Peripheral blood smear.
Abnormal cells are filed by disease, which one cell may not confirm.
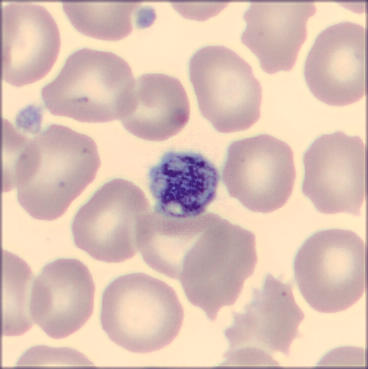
Cell type: giant platelet.